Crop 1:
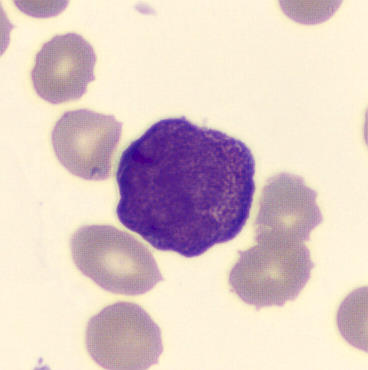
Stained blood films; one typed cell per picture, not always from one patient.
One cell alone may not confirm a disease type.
Acute promyelocytic leukemia (AML-M3) cell.
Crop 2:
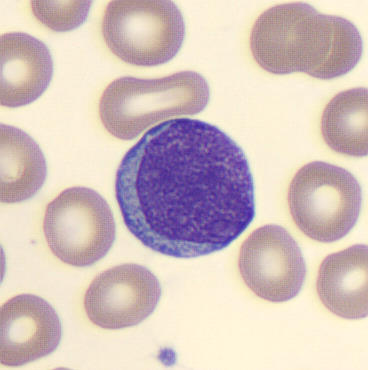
Myeloblast.
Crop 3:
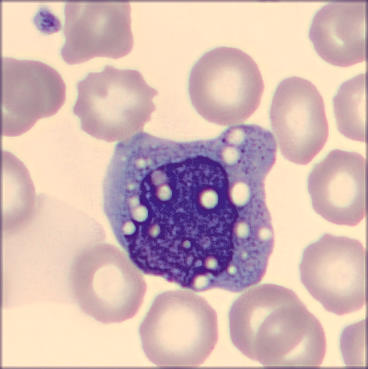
Monocyte.
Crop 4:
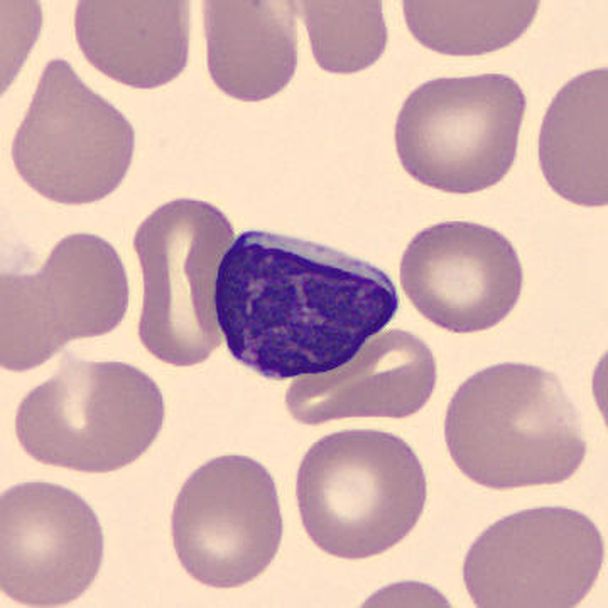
Chronic lymphocytic leukemia cell.